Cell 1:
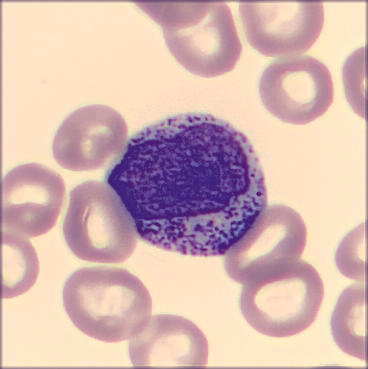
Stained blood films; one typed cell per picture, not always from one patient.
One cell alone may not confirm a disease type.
Promyelocyte.
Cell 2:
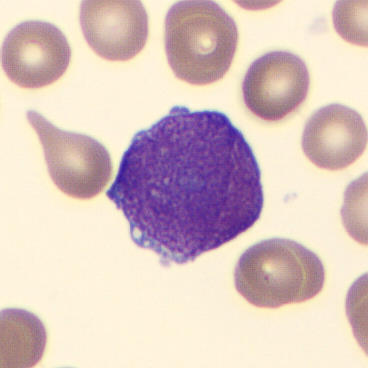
Acute promyelocytic leukemia (AML-M3) cell.
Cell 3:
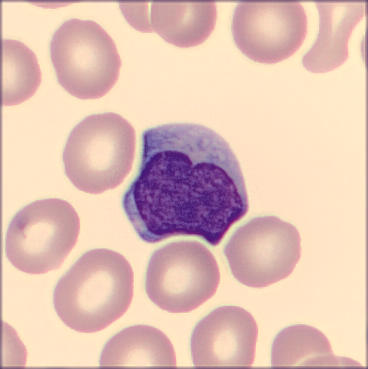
Lymphocyte.
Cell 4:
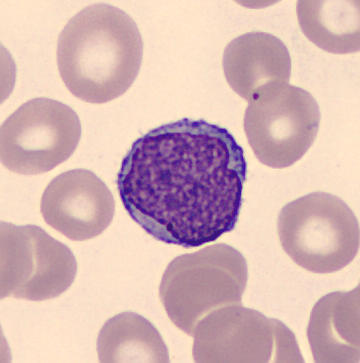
Mantle cell lymphoma cell.
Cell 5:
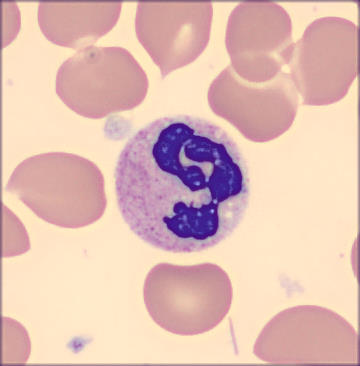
Neutrophil.
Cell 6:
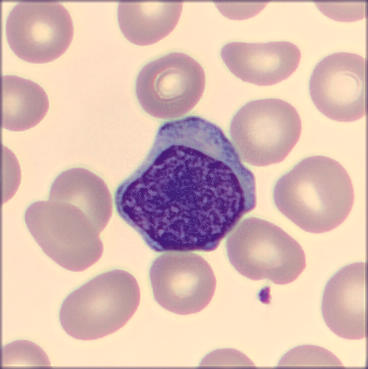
Chronic lymphocytic leukemia cell.